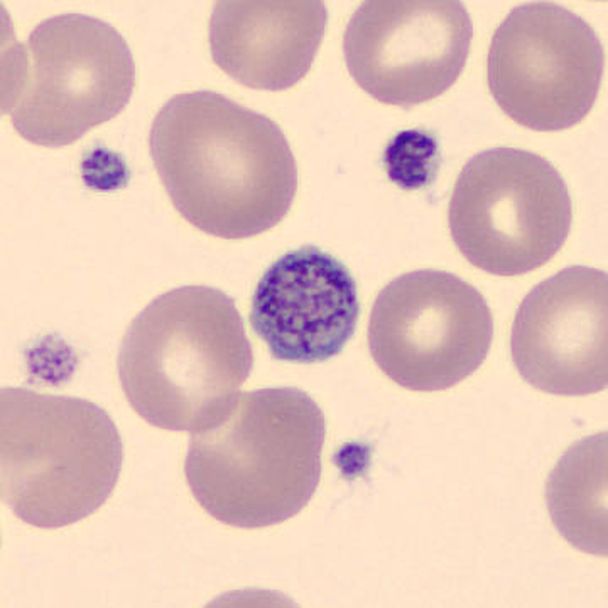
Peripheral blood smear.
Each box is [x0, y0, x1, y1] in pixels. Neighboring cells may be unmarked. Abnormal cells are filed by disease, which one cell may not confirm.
Giant platelet: [234, 232, 366, 352]